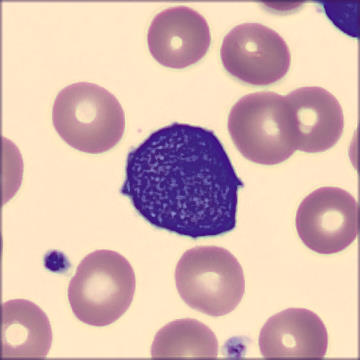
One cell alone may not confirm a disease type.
Stained blood film.
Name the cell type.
This is an acute promyelocytic leukemia (AML-M3) cell.